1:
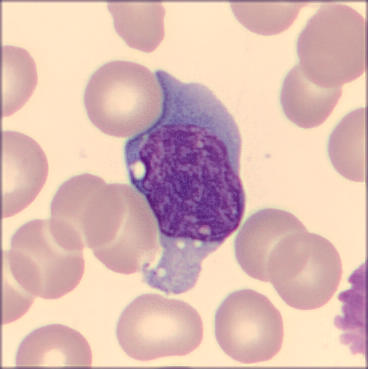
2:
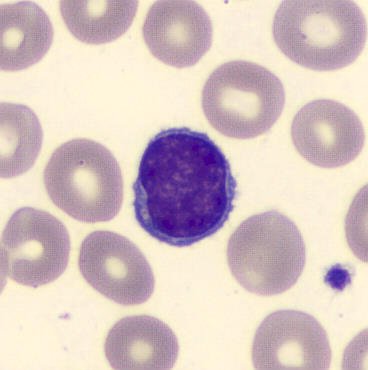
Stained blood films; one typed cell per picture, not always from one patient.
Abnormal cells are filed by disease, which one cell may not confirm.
1: hyperbasophilic/activated lymphocyte
2: lymphocyte